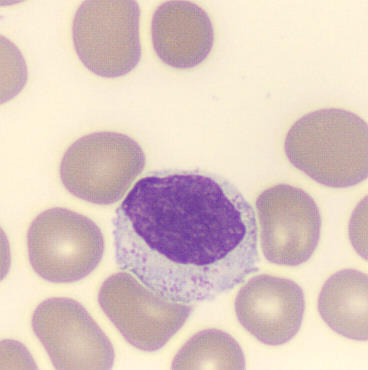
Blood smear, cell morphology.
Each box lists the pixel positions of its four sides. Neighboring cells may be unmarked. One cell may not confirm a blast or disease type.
Large granular lymphocyte: left=110, top=164, right=260, bottom=305